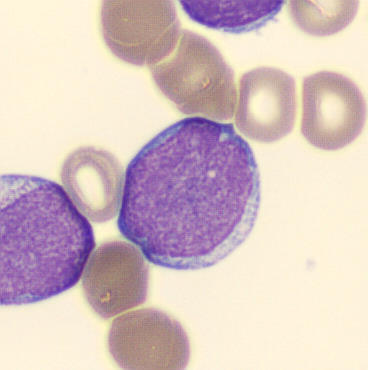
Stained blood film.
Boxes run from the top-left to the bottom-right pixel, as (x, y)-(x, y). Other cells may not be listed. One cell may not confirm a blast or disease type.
3 cells are marked: monoblast (3).
(0, 170)-(97, 310): monoblast
(114, 113)-(265, 273): monoblast
(166, 0)-(298, 36): monoblast